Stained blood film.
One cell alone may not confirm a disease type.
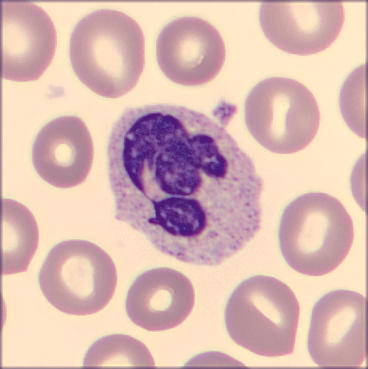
This is a neutrophil.